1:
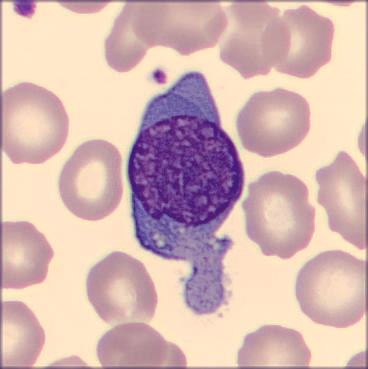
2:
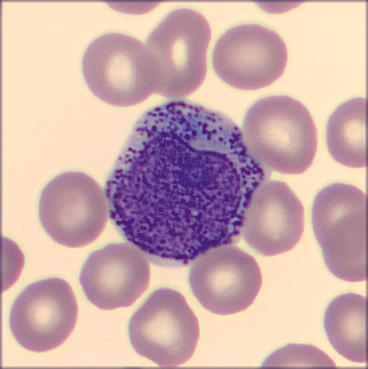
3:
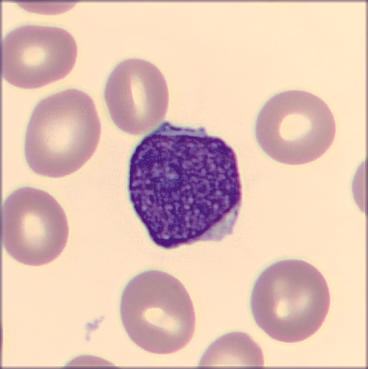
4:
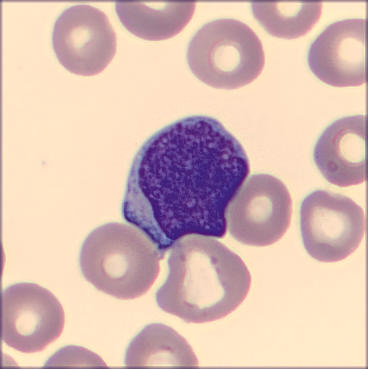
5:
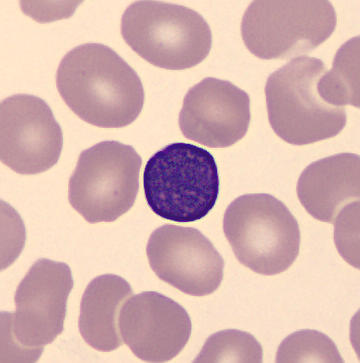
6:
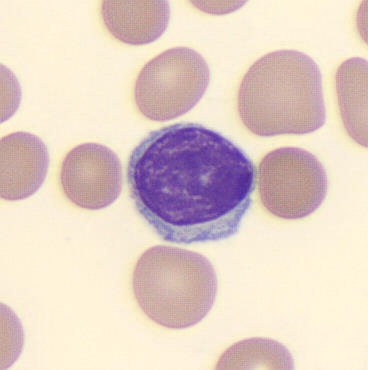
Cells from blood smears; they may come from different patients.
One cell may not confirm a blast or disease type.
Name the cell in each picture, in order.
1: hyperbasophilic/activated lymphocyte
2: myeloblast
3: lymphoblast
4: undifferentiated blast
5: follicular lymphoma cell
6: chronic lymphocytic leukemia cell